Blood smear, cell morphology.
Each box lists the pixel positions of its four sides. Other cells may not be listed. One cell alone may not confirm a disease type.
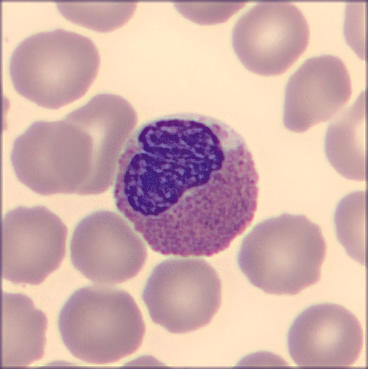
Eosinophil: left=113, top=111, right=260, bottom=260